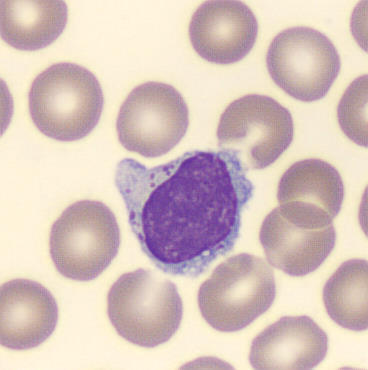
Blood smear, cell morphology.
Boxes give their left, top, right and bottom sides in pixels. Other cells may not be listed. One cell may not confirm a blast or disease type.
Large granular lymphocyte: left=114, top=145, right=253, bottom=279